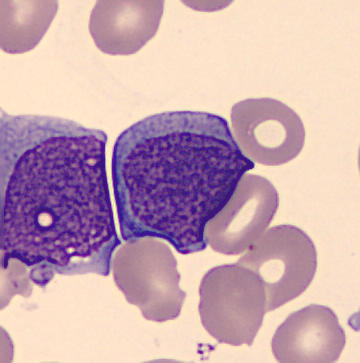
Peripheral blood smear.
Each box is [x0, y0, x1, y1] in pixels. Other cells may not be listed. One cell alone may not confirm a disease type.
Myeloblast: [0, 108, 121, 300]
Myeloblast: [107, 105, 251, 254]